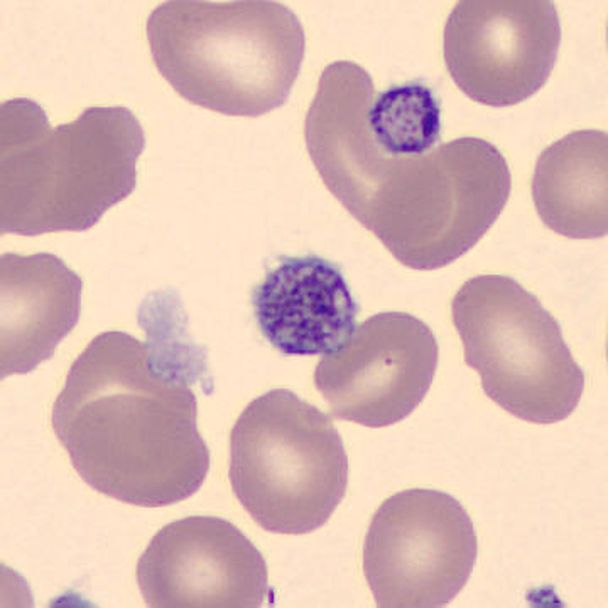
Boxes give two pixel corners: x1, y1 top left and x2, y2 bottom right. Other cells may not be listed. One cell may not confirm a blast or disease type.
Microscope photo of a blood film.
Giant platelet: x1=249 y1=253 x2=359 y2=361
Giant platelet: x1=331 y1=66 x2=468 y2=238